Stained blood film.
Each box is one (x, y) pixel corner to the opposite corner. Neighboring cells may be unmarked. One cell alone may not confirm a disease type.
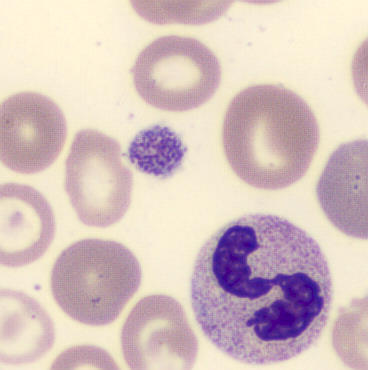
Giant platelet: (116, 102) to (262, 260)